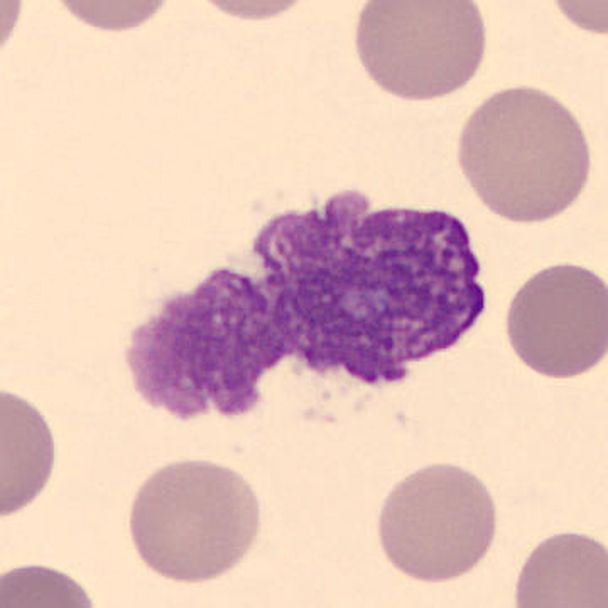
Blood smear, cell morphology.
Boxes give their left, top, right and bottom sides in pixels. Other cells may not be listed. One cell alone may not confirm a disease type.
left=212, top=186, right=495, bottom=397: lysed cell